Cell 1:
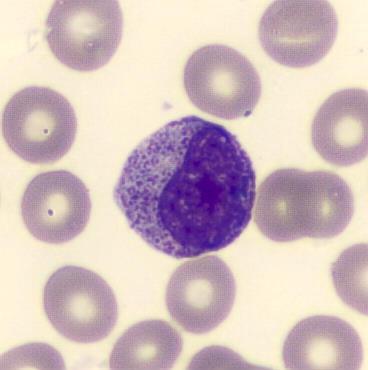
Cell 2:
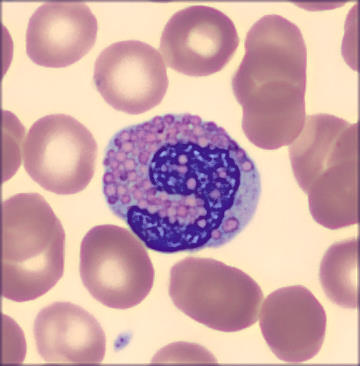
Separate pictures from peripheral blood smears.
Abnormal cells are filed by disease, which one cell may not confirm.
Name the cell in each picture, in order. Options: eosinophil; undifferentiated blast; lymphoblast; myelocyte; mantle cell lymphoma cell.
Cell 1: myelocyte
Cell 2: eosinophil